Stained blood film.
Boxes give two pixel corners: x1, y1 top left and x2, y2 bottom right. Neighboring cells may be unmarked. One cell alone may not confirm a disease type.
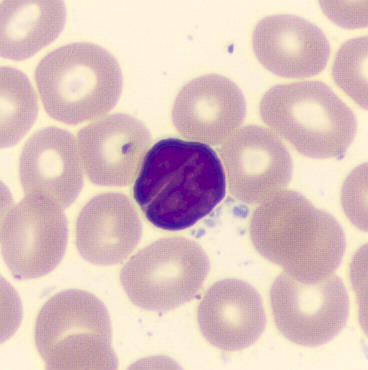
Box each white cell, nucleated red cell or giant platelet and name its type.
Follicular lymphoma cell: x1=133 y1=136 x2=226 y2=232